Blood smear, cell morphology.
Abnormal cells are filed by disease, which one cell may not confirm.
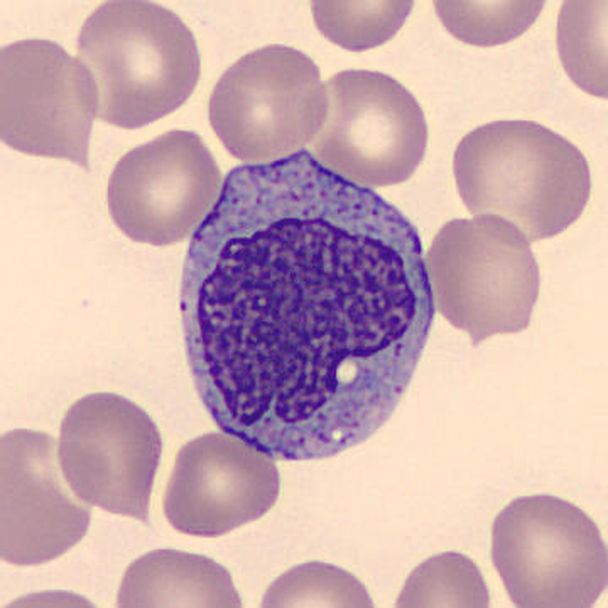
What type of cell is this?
Monocyte.